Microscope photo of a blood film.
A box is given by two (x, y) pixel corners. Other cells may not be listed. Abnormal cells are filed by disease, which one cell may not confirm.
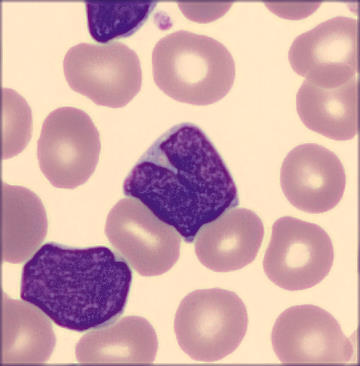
Follicular lymphoma cell: (20, 242)-(131, 329)
Follicular lymphoma cell: (124, 121)-(238, 241)